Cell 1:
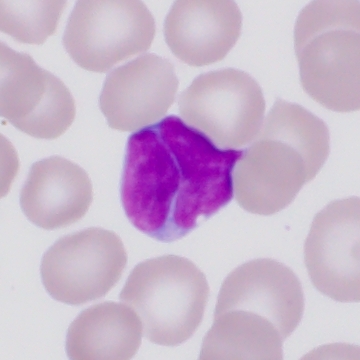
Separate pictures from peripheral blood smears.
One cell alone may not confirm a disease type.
Follicular lymphoma cell.
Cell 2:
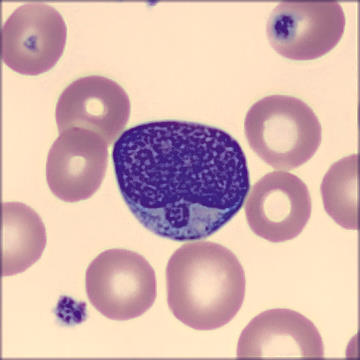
Myeloblast.
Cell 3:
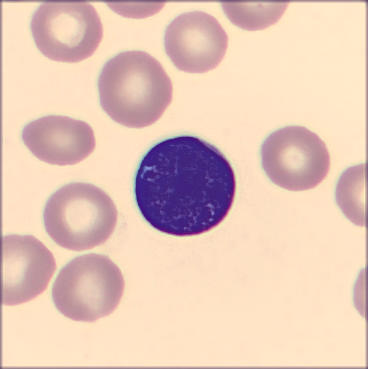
Lymphoblast.
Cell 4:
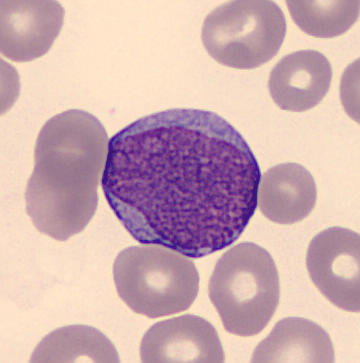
Myeloblast.